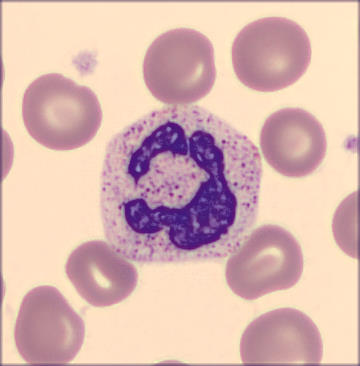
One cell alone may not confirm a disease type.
Peripheral blood smear.
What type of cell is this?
The cell is a neutrophil.